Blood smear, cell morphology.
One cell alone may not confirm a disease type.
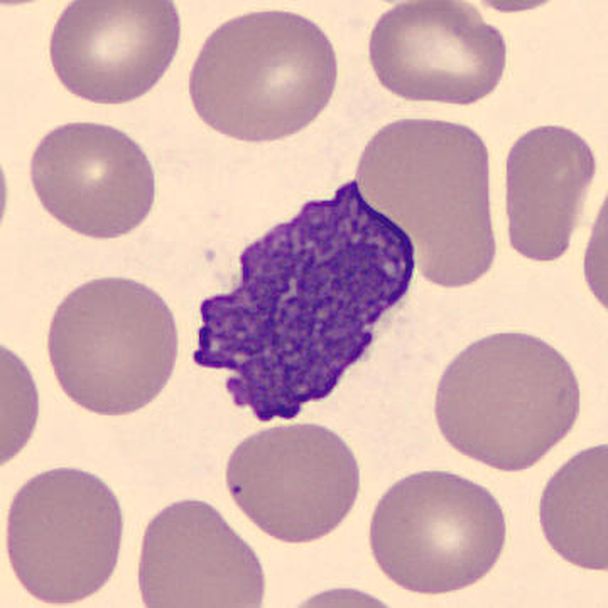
Lysed cell.